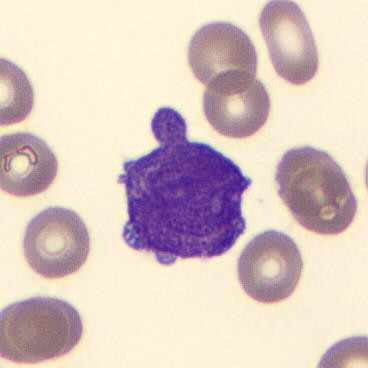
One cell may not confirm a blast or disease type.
Stained blood film.
Acute promyelocytic leukemia (AML-M3) cell.